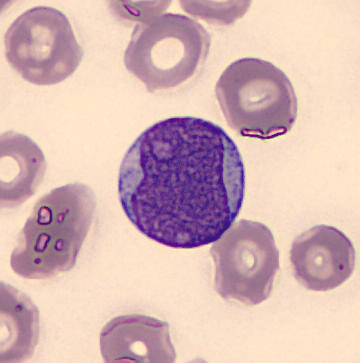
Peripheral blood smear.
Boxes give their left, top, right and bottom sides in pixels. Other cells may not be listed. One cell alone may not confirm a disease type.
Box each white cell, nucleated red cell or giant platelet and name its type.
Myeloblast: left=115, top=114, right=248, bottom=251